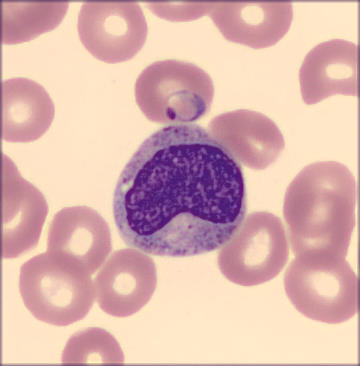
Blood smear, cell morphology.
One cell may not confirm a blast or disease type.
Classified as a metamyelocyte.